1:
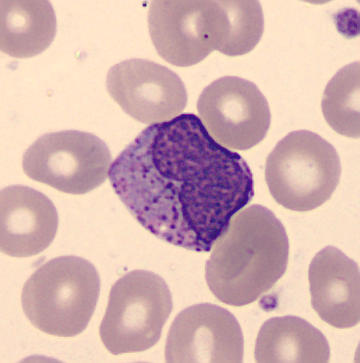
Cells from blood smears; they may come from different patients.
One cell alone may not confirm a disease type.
Metamyelocyte.
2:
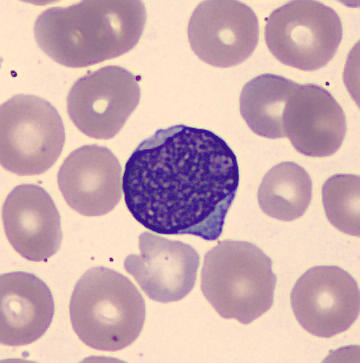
Undifferentiated blast.
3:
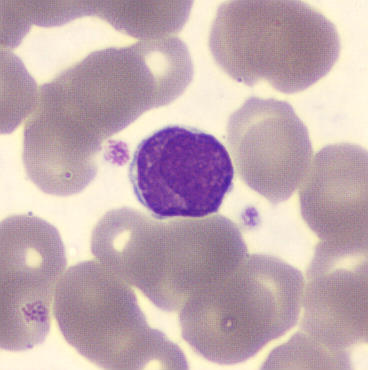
Sézary cell.
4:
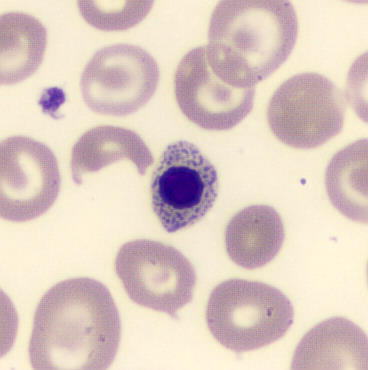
Erythroblast.
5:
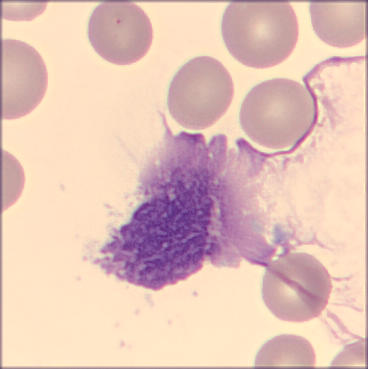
Lysed cell.
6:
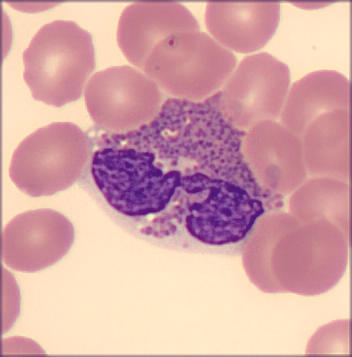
Eosinophil.